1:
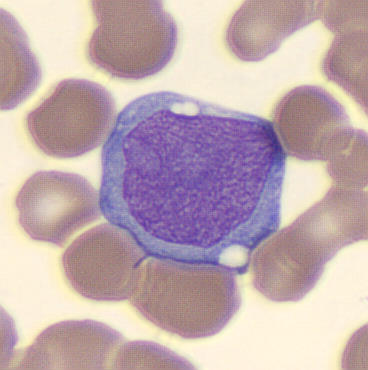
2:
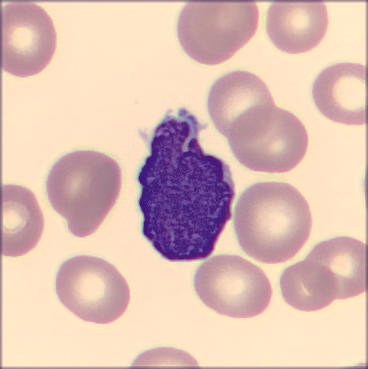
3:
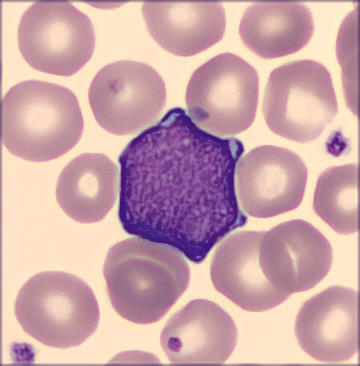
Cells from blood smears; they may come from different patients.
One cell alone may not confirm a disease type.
1: monoblast
2: lymphoblast
3: lymphoblast